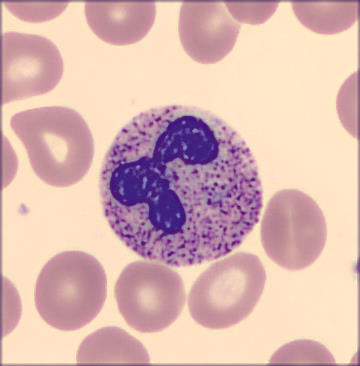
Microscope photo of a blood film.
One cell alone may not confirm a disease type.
The cell is a neutrophil.